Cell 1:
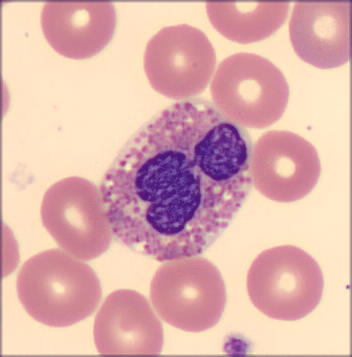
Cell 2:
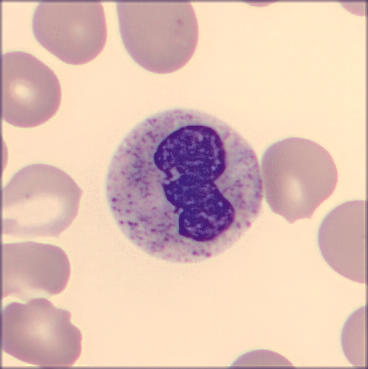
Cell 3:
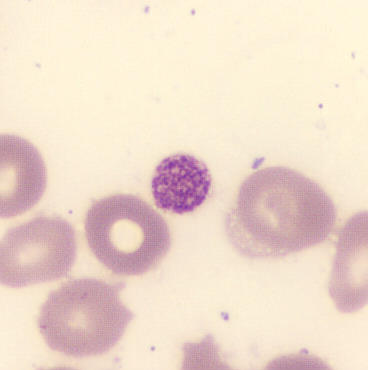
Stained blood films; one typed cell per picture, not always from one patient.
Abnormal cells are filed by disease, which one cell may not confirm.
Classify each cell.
Cell 1: eosinophil
Cell 2: neutrophil
Cell 3: giant platelet